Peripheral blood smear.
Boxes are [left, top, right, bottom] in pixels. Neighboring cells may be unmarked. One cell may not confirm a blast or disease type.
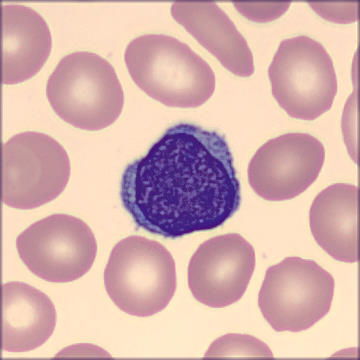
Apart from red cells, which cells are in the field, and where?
Lymphocyte: [117, 121, 241, 240]